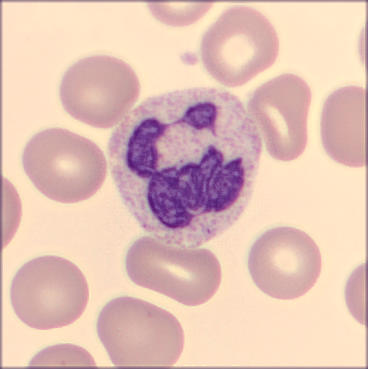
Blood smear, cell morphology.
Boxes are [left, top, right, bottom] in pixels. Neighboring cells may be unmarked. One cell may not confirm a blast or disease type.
Neutrophil: [106, 83, 262, 250]